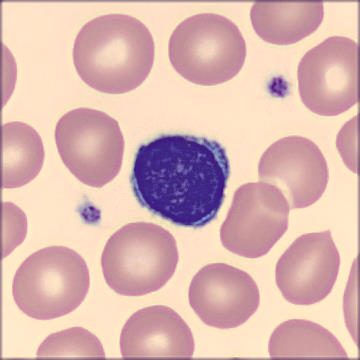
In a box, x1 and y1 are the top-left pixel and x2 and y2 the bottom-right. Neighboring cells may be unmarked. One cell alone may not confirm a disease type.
Blood smear, cell morphology.
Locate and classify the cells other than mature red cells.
Chronic lymphocytic leukemia cell: x1=131 y1=130 x2=230 y2=228